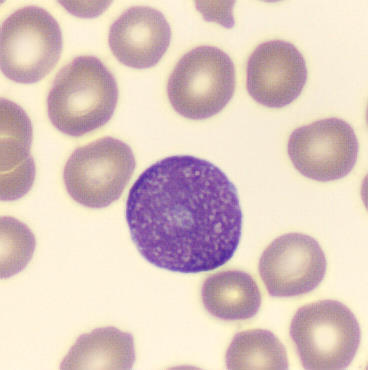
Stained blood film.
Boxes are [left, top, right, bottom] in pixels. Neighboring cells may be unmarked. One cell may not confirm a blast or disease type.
Undifferentiated blast: [124, 152, 244, 276]